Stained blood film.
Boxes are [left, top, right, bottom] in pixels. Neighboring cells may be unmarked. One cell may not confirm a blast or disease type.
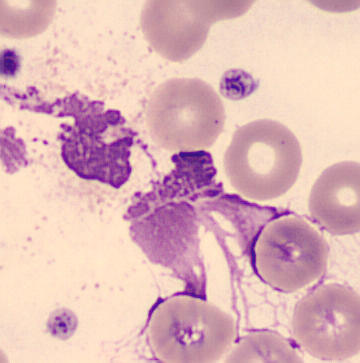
[125, 169, 319, 337]: lysed cell